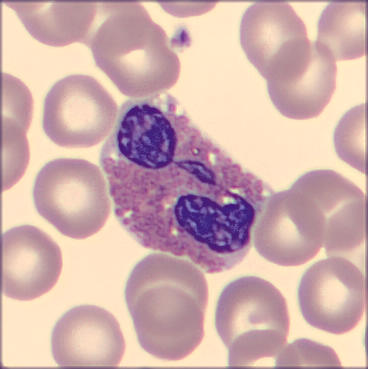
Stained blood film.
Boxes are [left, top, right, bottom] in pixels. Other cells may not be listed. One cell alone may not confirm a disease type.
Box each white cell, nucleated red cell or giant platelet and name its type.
Eosinophil: [99, 91, 264, 277]